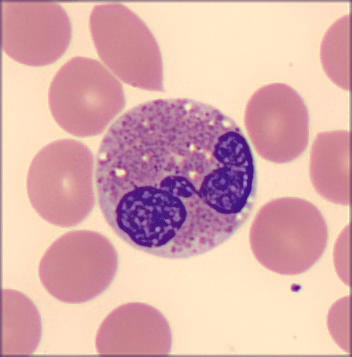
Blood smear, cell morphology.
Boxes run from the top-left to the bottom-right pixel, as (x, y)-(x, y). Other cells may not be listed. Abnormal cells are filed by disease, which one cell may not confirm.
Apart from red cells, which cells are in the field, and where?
Eosinophil: (94, 95)-(260, 261)